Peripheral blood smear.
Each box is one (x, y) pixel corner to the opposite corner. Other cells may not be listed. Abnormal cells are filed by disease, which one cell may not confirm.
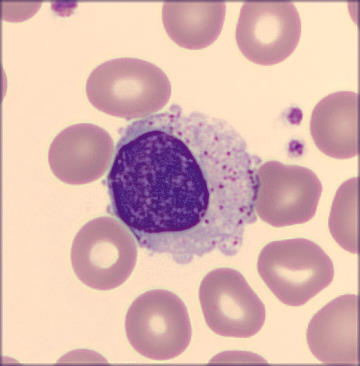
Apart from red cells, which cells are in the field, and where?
Large granular lymphocyte: (104, 105) to (257, 264)